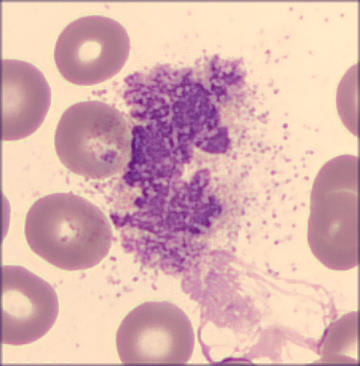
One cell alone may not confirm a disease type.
Microscope photo of a blood film.
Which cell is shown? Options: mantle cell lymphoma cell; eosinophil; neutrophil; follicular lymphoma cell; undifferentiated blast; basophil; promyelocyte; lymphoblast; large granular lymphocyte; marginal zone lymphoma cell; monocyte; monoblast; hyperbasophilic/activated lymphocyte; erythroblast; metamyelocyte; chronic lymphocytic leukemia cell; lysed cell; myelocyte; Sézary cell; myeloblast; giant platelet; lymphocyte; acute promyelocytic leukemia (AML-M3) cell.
Lysed cell.